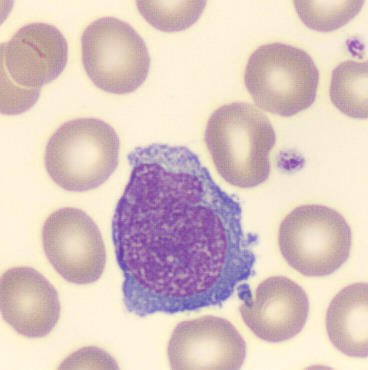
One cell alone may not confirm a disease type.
Blood smear, cell morphology.
Hyperbasophilic/activated lymphocyte.